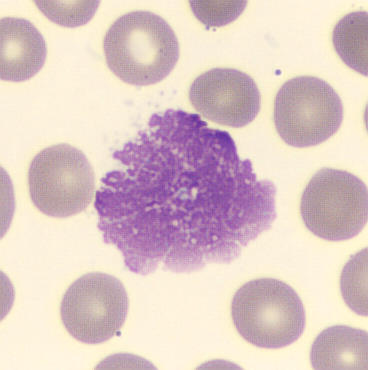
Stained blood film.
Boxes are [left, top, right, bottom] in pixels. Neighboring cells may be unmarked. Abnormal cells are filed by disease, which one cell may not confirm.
Lysed cell: [90, 105, 275, 275]